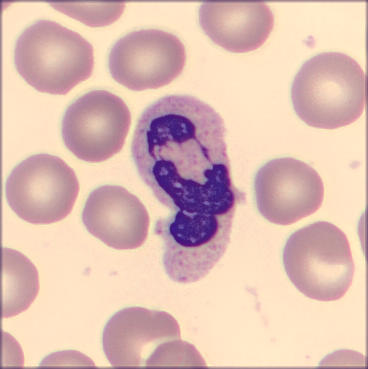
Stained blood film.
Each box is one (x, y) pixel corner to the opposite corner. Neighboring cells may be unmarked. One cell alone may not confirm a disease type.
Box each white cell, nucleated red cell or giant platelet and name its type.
Neutrophil: (136, 93) to (234, 287)